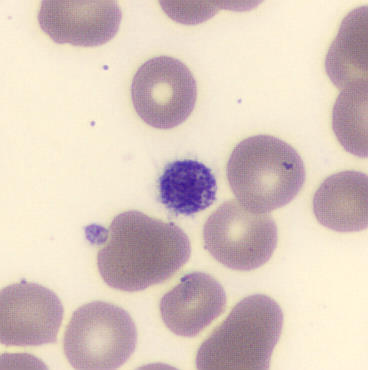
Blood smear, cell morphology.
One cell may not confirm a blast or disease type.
This is a giant platelet.